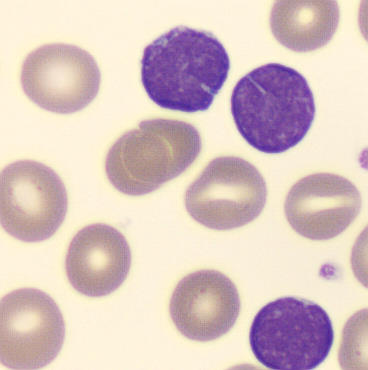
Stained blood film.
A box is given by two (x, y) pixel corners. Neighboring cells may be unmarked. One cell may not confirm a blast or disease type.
(138, 23)-(231, 112): follicular lymphoma cell
(228, 61)-(316, 153): follicular lymphoma cell